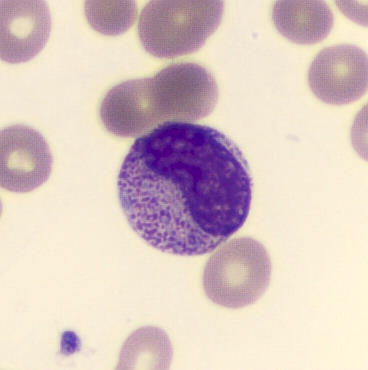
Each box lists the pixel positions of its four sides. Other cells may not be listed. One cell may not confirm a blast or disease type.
Blood smear, cell morphology.
Metamyelocyte: left=113, top=120, right=255, bottom=259